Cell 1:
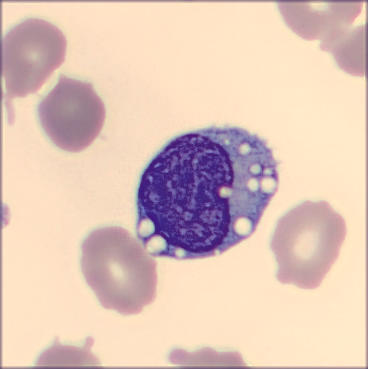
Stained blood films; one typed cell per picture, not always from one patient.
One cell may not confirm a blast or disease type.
Monocyte.
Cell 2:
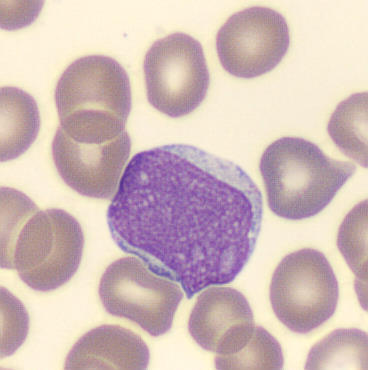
Undifferentiated blast.
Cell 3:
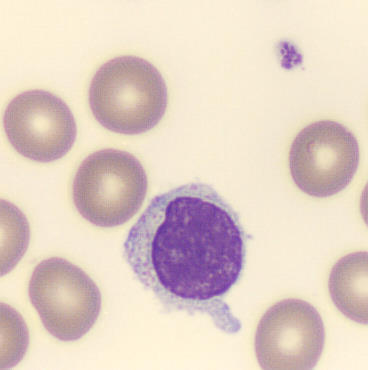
Large granular lymphocyte.
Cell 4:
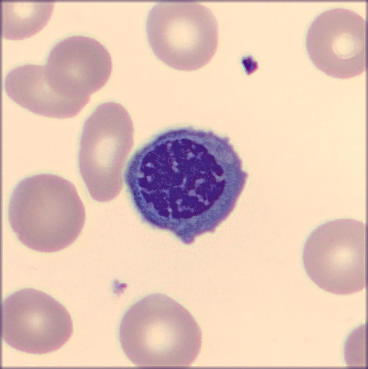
Erythroblast.